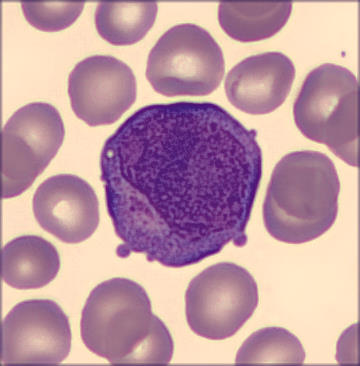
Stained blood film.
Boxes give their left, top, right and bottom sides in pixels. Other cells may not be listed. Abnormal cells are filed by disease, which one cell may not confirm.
Acute promyelocytic leukemia (AML-M3) cell: left=98, top=100, right=263, bottom=267